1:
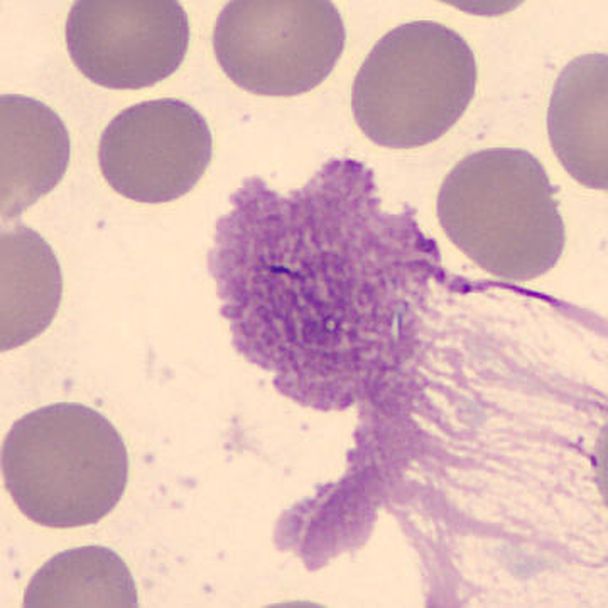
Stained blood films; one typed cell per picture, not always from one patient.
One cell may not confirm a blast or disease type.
Lysed cell.
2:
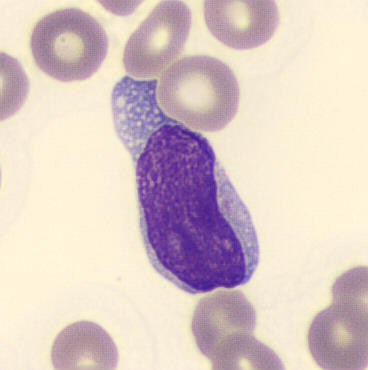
Undifferentiated blast.
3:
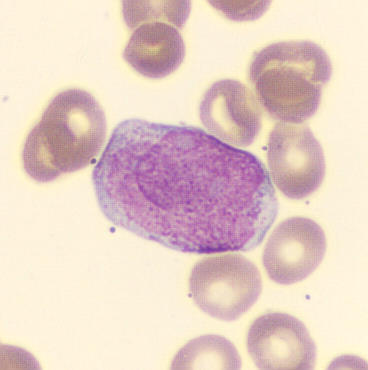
Acute promyelocytic leukemia (AML-M3) cell.